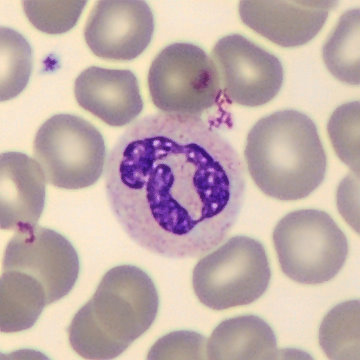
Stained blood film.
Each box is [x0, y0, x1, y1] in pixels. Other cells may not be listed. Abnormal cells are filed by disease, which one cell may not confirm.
Neutrophil: [102, 111, 246, 261]